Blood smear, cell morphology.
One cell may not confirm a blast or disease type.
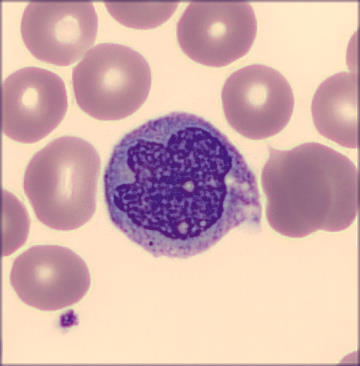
This is a monocyte.